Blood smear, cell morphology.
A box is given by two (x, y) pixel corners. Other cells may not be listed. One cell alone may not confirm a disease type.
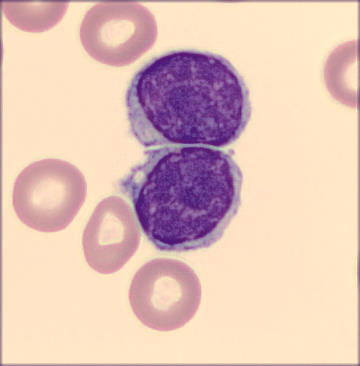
Chronic lymphocytic leukemia cell: (123, 47)-(252, 154)
Chronic lymphocytic leukemia cell: (124, 143)-(243, 252)